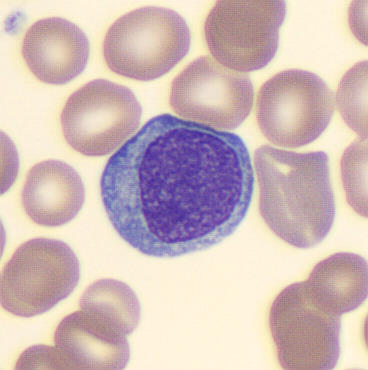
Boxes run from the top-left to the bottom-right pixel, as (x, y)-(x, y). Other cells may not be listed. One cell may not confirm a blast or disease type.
Microscope photo of a blood film.
Hyperbasophilic/activated lymphocyte: (95, 110)-(259, 261)